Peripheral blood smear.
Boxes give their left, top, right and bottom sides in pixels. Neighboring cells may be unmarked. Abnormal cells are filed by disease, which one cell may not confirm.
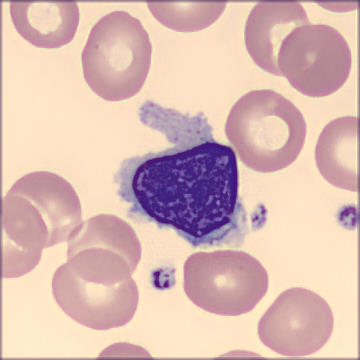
Large granular lymphocyte: left=117, top=103, right=245, bottom=251